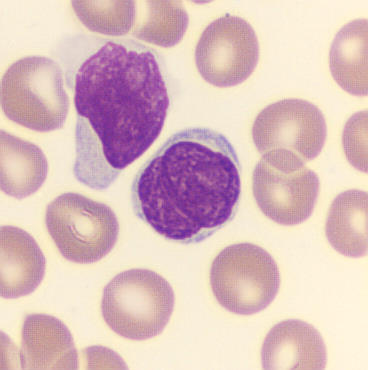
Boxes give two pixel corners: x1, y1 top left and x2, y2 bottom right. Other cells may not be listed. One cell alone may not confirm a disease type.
Peripheral blood smear.
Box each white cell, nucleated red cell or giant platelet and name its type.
Sézary cell: x1=64 y1=46 x2=166 y2=164
Sézary cell: x1=132 y1=124 x2=243 y2=245